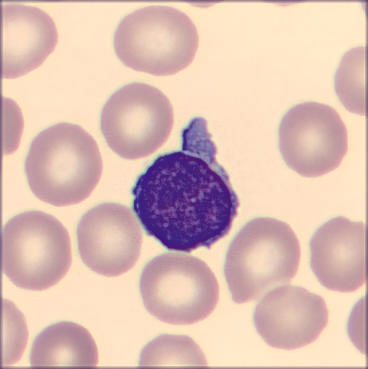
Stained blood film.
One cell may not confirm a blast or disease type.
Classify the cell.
The cell is a lymphoblast.